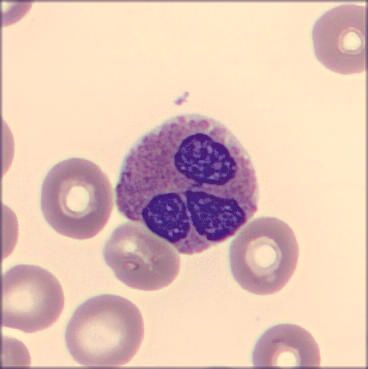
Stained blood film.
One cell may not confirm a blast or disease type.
Cell type: eosinophil.